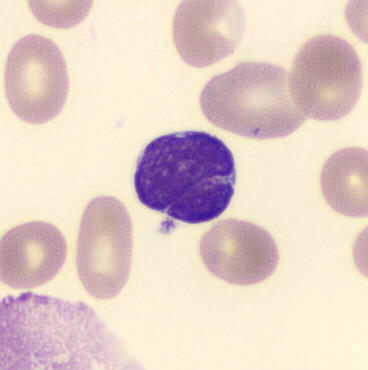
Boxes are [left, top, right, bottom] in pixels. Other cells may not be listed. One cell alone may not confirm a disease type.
Microscope photo of a blood film.
Lysed cell: [0, 284, 144, 370]
Mantle cell lymphoma cell: [132, 126, 241, 223]